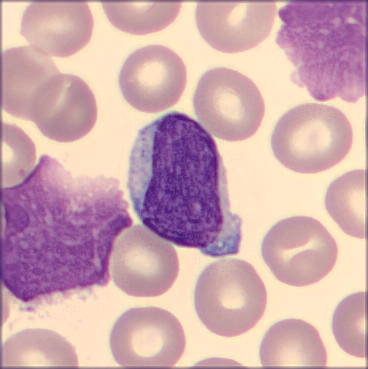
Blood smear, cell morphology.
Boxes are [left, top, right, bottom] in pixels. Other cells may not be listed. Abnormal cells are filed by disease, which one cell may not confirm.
3 cells are marked: lysed cell (2) and chronic lymphocytic leukemia cell (1).
[0, 174, 115, 290]: lysed cell
[125, 108, 240, 256]: chronic lymphocytic leukemia cell
[270, 3, 368, 109]: lysed cell